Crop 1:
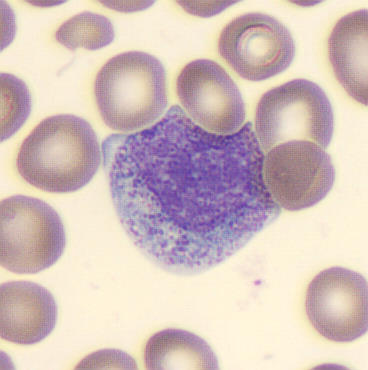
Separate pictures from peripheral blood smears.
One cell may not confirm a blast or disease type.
Promyelocyte.
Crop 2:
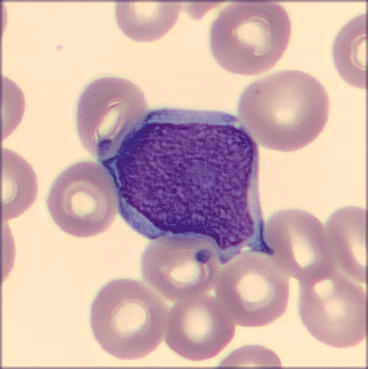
Myeloblast.